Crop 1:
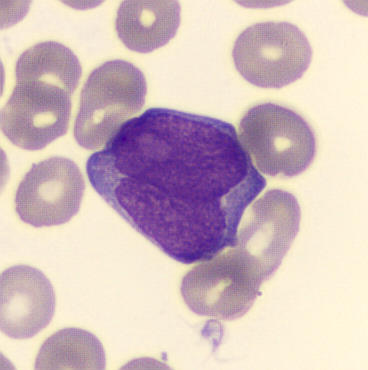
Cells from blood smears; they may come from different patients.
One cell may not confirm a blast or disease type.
Monoblast.
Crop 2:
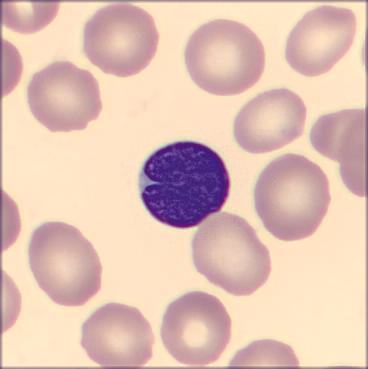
Follicular lymphoma cell.